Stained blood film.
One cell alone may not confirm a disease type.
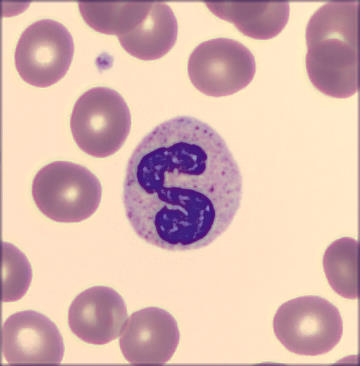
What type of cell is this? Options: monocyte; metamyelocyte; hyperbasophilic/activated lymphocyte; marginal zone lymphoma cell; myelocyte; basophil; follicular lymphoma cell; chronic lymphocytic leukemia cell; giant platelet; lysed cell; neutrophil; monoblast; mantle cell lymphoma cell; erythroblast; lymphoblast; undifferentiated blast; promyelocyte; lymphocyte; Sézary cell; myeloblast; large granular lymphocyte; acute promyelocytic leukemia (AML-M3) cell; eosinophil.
Neutrophil.